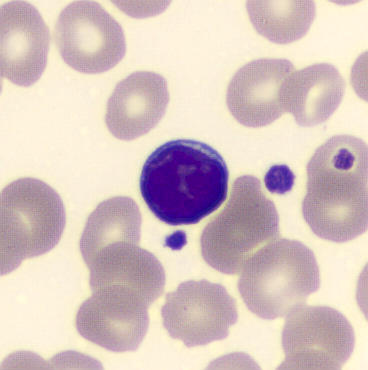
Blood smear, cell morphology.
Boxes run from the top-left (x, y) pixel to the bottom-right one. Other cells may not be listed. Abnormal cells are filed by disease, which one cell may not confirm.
(138, 135) to (230, 226): chronic lymphocytic leukemia cell